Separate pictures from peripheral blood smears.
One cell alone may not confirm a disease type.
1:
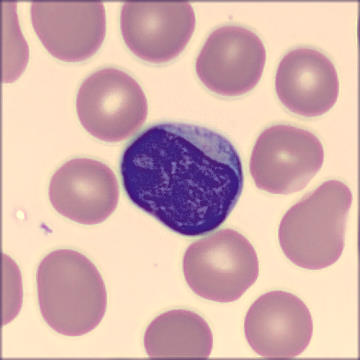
Chronic lymphocytic leukemia cell.
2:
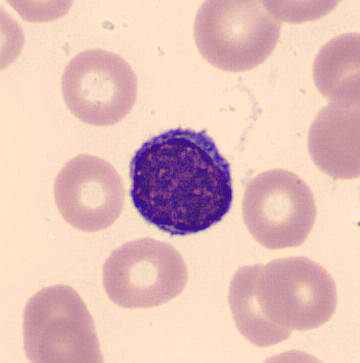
Marginal zone lymphoma cell.